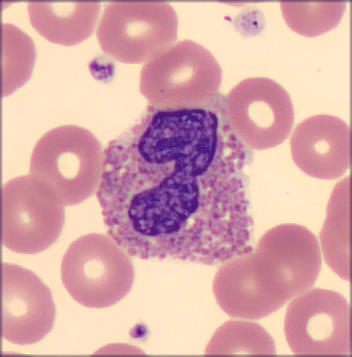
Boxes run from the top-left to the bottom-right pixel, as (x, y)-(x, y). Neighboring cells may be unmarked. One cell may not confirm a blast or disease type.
Microscope photo of a blood film.
(94, 95)-(253, 268): eosinophil